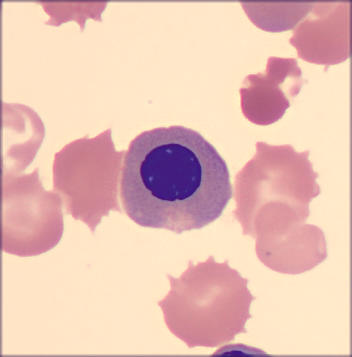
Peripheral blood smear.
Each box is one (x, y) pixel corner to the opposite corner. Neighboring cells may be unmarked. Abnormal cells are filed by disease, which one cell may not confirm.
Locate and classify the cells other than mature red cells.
Erythroblast: (120, 123) to (231, 235)
Erythroblast: (188, 343) to (291, 356)